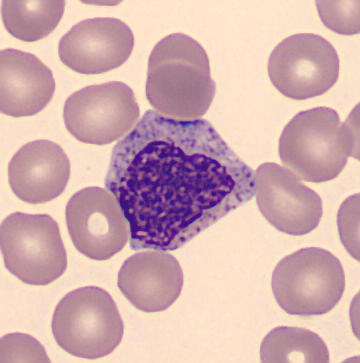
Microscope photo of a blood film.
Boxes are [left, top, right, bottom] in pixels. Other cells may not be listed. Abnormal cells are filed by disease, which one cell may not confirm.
Metamyelocyte: [102, 106, 253, 255]